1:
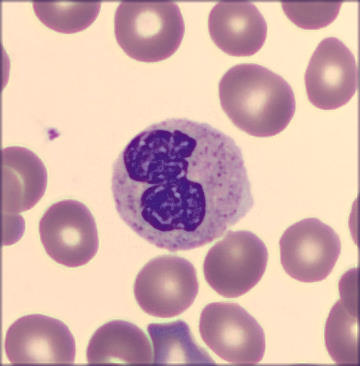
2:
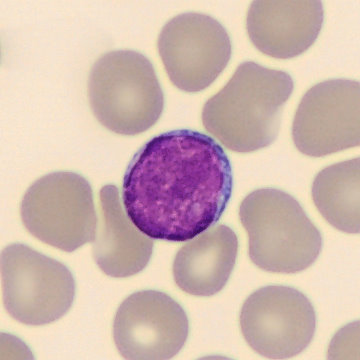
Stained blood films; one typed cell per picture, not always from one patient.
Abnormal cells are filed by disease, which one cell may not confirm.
1: neutrophil
2: chronic lymphocytic leukemia cell